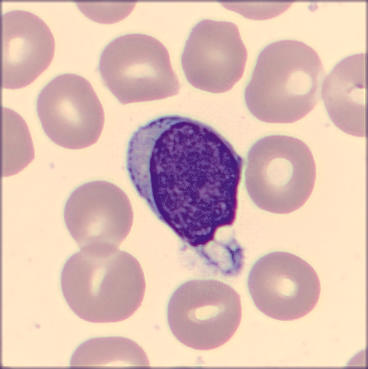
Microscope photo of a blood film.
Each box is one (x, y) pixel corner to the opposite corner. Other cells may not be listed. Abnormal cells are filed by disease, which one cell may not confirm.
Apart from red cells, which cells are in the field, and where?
Chronic lymphocytic leukemia cell: (126, 112) to (242, 262)